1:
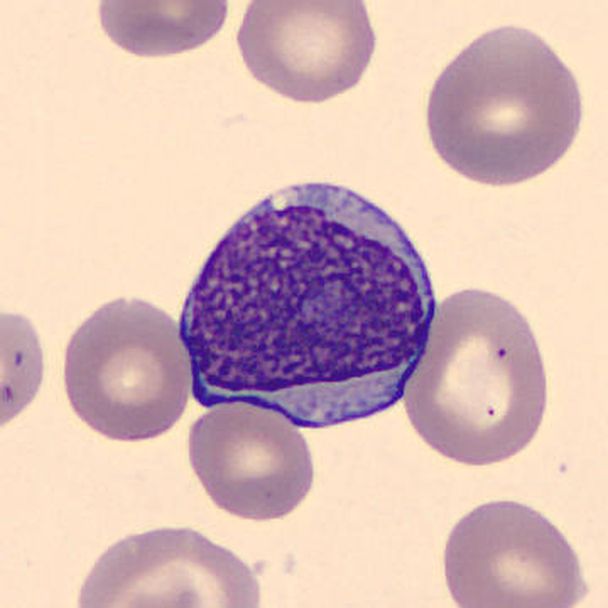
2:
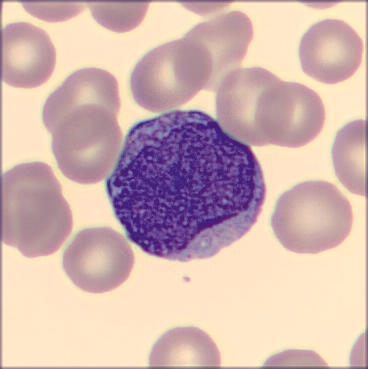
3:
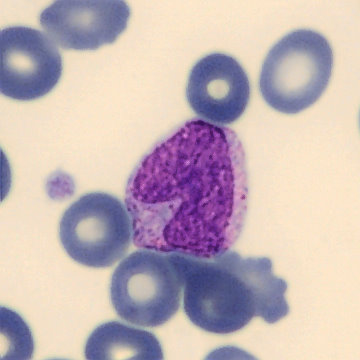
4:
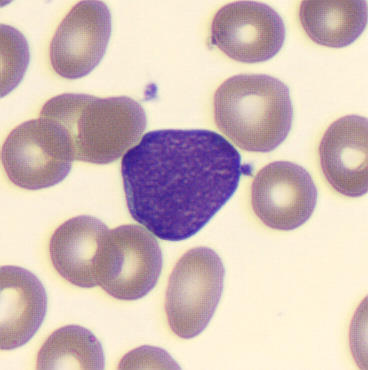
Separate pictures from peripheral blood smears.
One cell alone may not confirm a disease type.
1: myeloblast
2: acute promyelocytic leukemia (AML-M3) cell
3: metamyelocyte
4: lymphoblast